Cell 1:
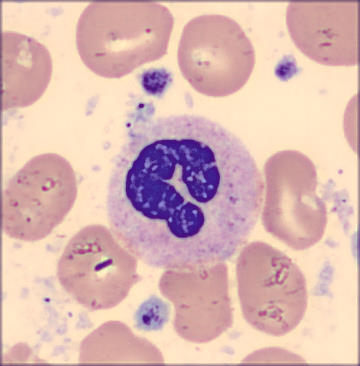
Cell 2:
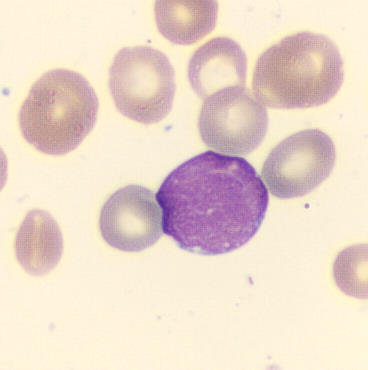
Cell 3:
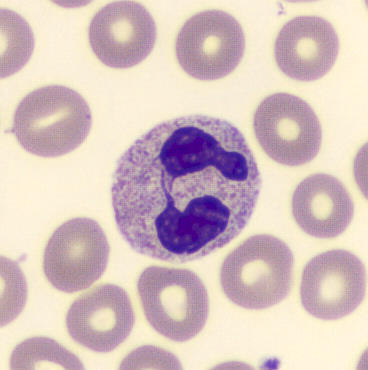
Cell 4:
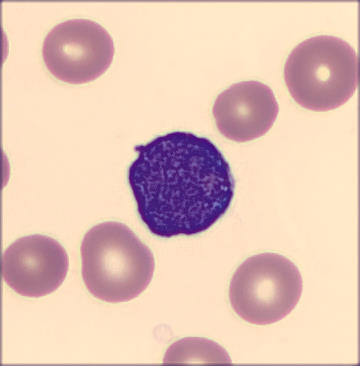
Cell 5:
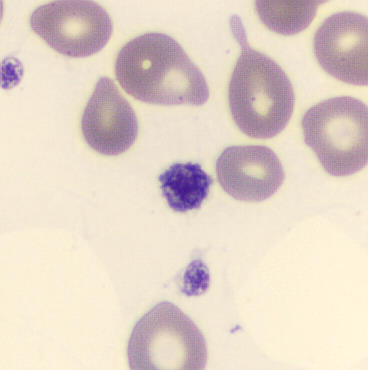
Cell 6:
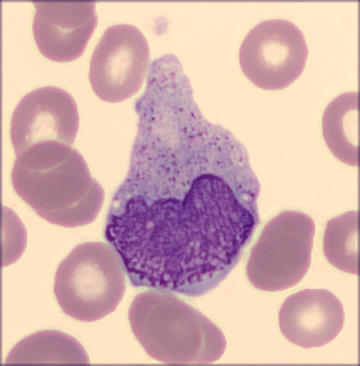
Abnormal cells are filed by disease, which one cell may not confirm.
Stained blood films; one typed cell per picture, not always from one patient.
Cell 1: neutrophil
Cell 2: lymphoblast
Cell 3: neutrophil
Cell 4: lymphoblast
Cell 5: giant platelet
Cell 6: monocyte